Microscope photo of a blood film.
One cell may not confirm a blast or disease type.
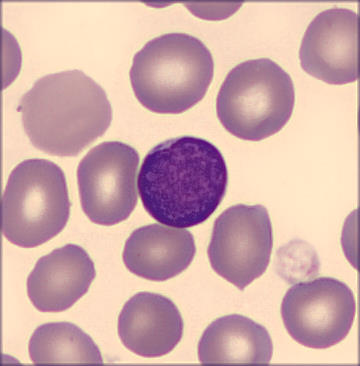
The cell is a follicular lymphoma cell.